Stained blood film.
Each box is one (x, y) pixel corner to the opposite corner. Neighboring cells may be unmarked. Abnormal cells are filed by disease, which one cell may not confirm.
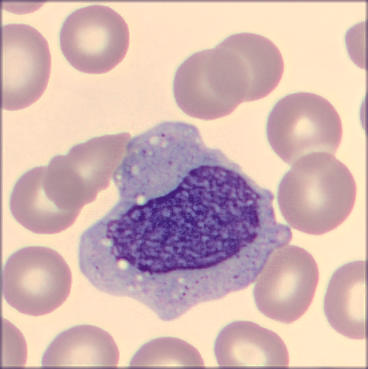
(80, 119) to (284, 321): monocyte